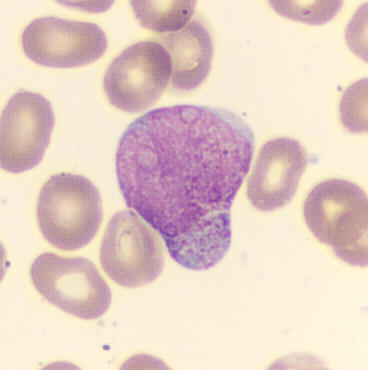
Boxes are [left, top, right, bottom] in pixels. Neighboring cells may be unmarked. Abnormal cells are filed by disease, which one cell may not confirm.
Microscope photo of a blood film.
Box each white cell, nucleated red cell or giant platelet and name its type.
Acute promyelocytic leukemia (AML-M3) cell: [111, 102, 257, 272]